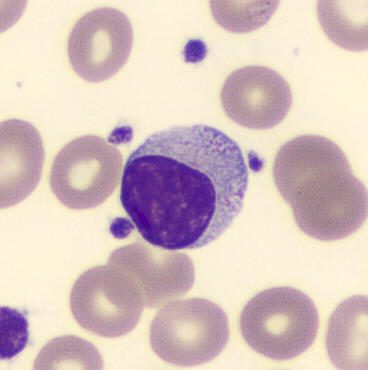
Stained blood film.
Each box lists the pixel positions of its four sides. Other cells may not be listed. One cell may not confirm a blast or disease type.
left=120, top=122, right=250, bottom=252: large granular lymphocyte